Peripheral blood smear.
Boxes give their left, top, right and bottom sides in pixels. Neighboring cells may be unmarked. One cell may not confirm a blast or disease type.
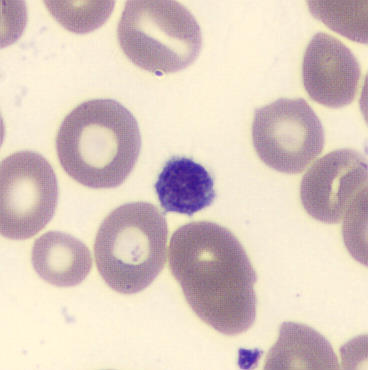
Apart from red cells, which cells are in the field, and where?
Giant platelet: left=153, top=155, right=217, bottom=216